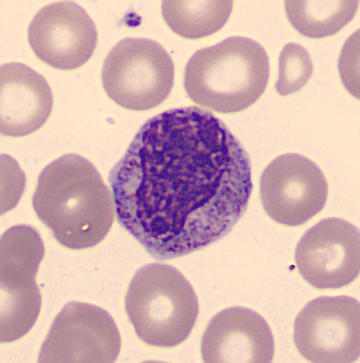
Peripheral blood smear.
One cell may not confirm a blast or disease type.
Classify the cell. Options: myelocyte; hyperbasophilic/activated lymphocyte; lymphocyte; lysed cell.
This is a myelocyte.